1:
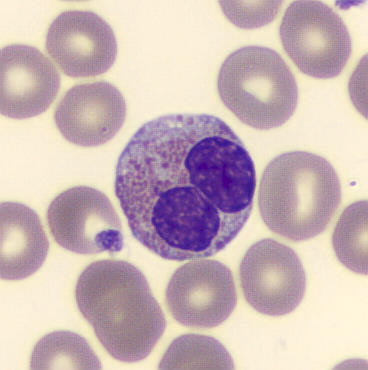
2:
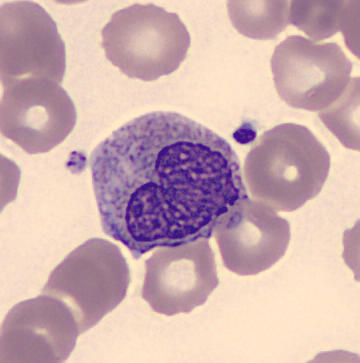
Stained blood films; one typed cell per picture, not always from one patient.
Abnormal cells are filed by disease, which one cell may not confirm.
1: eosinophil
2: metamyelocyte